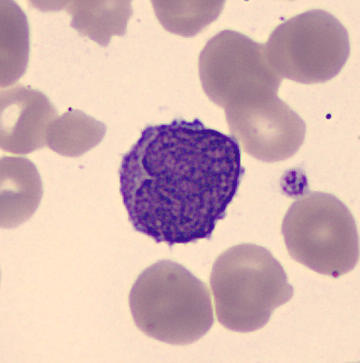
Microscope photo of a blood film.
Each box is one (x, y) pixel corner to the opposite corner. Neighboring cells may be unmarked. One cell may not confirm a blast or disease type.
Acute promyelocytic leukemia (AML-M3) cell: (117, 116) to (245, 245)